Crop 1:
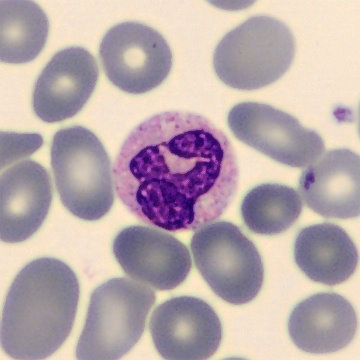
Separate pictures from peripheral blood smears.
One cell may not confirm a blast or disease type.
Neutrophil.
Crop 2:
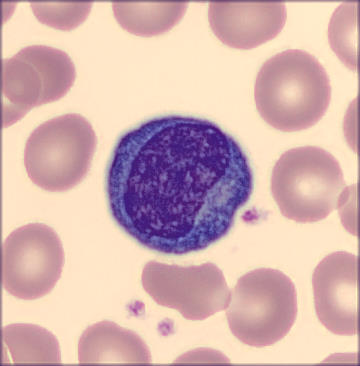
Hyperbasophilic/activated lymphocyte.
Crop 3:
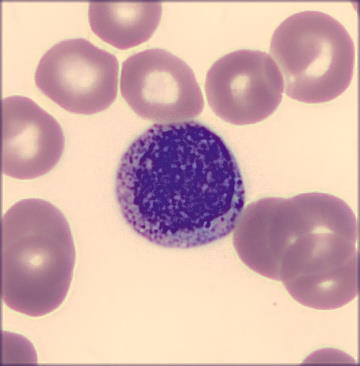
Myelocyte.